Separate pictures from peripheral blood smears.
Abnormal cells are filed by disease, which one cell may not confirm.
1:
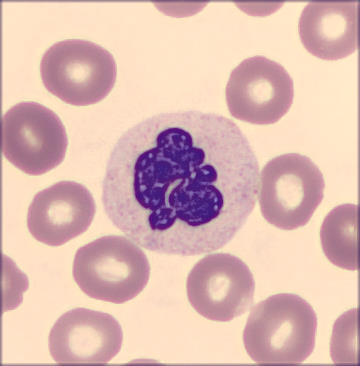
Neutrophil.
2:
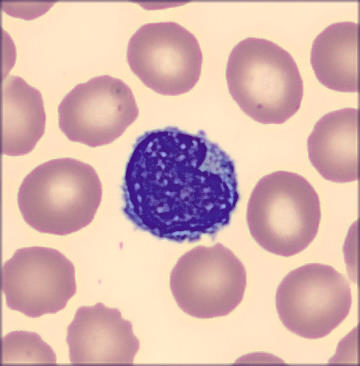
Follicular lymphoma cell.